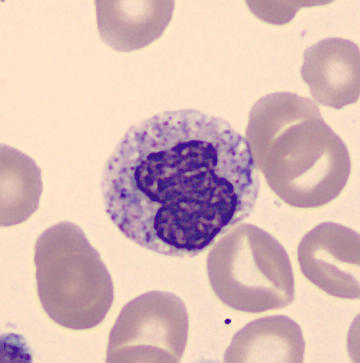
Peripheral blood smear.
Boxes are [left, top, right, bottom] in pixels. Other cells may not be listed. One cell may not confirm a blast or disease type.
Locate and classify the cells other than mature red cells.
Metamyelocyte: [98, 106, 256, 259]